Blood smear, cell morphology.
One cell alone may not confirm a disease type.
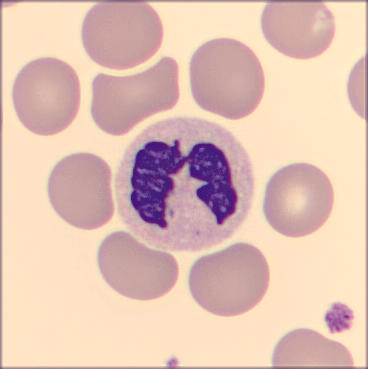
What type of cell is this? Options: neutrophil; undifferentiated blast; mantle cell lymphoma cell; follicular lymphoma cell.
Neutrophil.